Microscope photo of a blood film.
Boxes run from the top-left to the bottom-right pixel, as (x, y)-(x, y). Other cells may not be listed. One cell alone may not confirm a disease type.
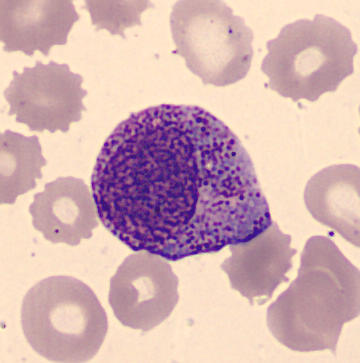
Promyelocyte: (88, 99)-(266, 262)